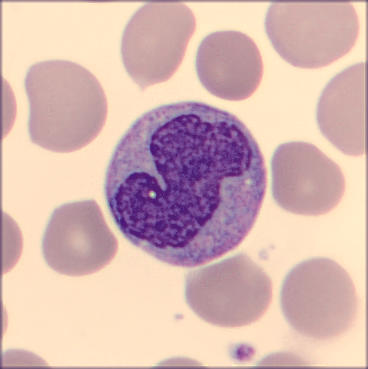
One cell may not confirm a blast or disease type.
Stained blood film.
Classified as a monocyte.